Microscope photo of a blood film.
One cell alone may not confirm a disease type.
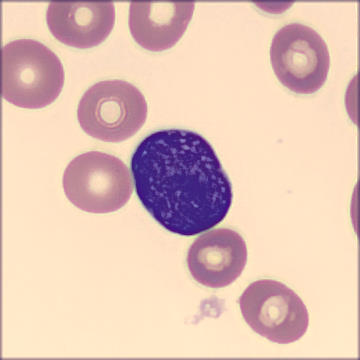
Cell type: lymphoblast.